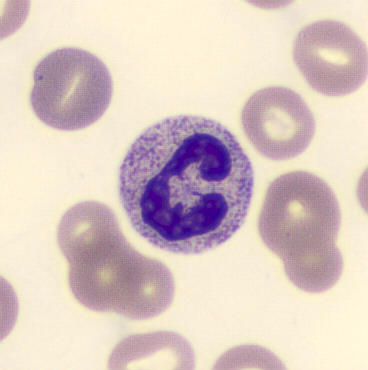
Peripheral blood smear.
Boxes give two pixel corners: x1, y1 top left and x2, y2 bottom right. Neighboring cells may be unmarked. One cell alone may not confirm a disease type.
x1=116 y1=110 x2=257 y2=258: neutrophil